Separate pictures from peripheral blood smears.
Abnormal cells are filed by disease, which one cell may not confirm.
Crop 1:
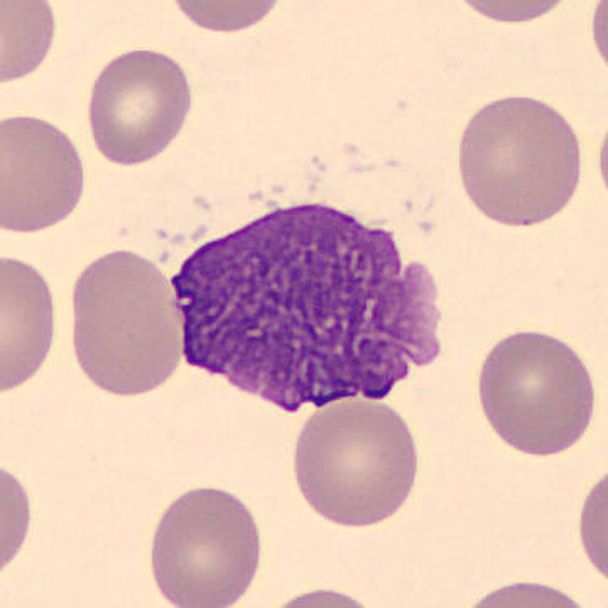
Lysed cell.
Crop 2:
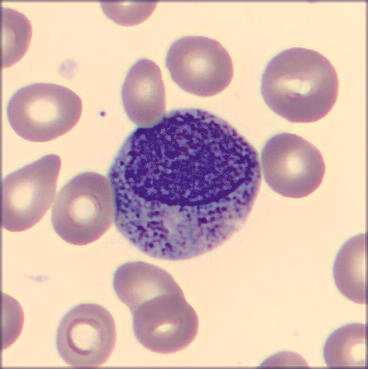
Myelocyte.
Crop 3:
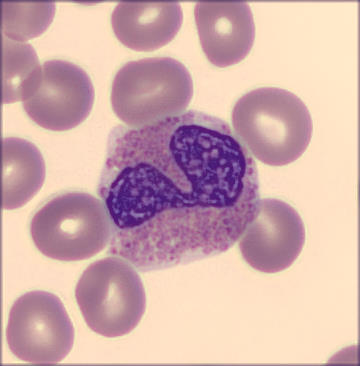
Eosinophil.
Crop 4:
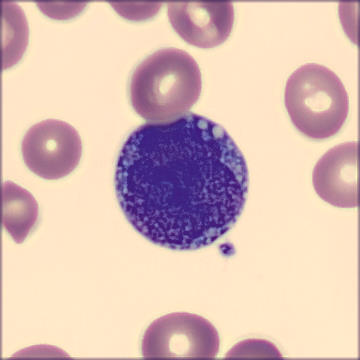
Acute promyelocytic leukemia (AML-M3) cell.
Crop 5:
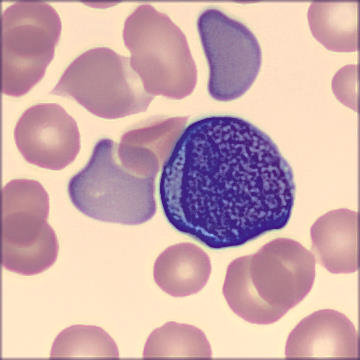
Lymphoblast.
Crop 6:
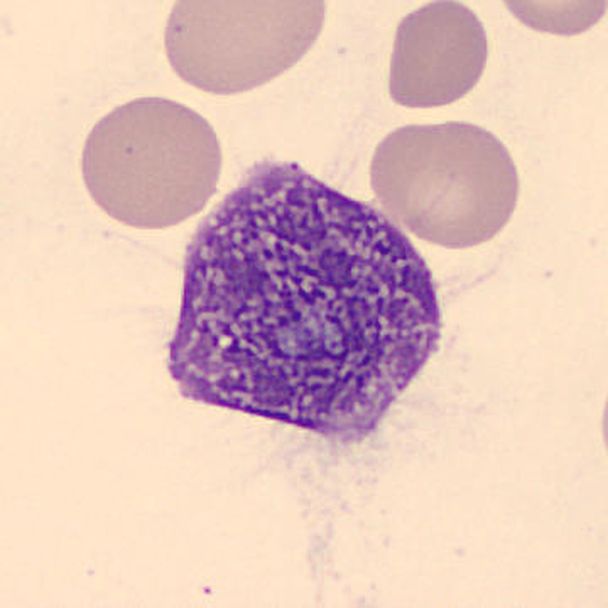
Lysed cell.